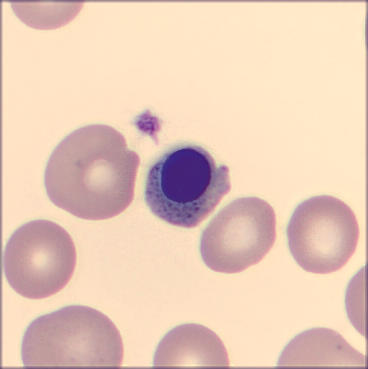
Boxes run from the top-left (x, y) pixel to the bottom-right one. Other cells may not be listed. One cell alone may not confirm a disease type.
Peripheral blood smear.
(140, 142) to (232, 227): erythroblast